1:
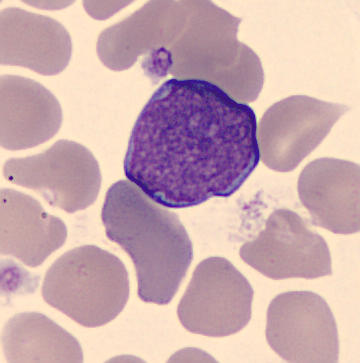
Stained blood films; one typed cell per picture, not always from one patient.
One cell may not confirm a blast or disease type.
Lymphoblast.
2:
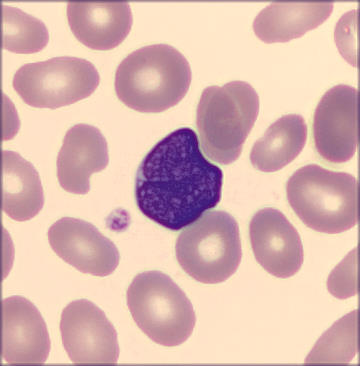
Lymphoblast.
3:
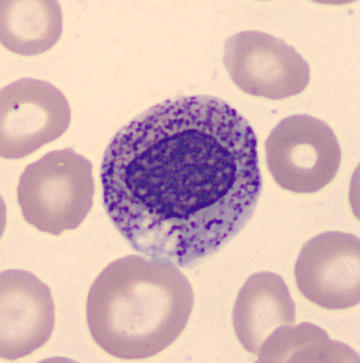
Myelocyte.